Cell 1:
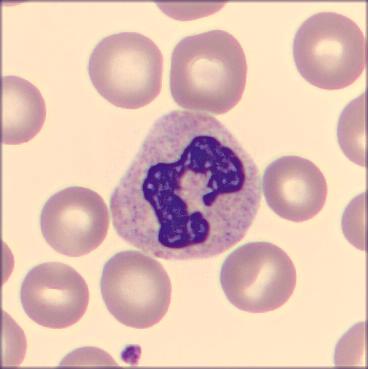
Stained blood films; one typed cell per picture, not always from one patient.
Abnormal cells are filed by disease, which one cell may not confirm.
Neutrophil.
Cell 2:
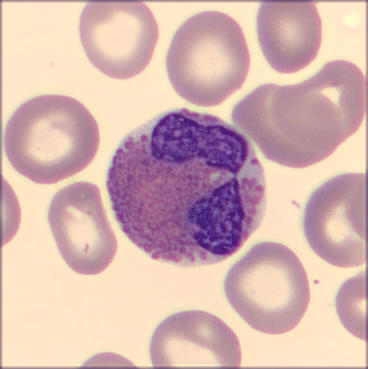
Eosinophil.
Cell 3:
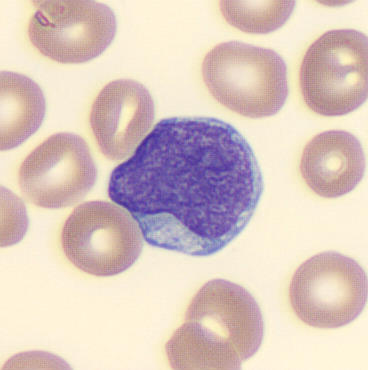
Undifferentiated blast.